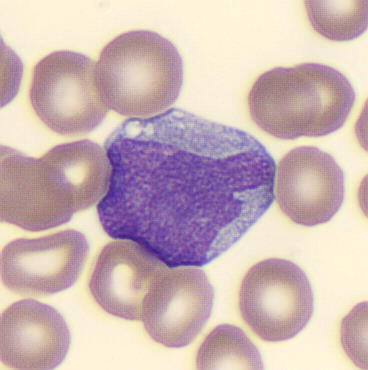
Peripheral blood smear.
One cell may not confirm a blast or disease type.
Cell type: myeloblast.